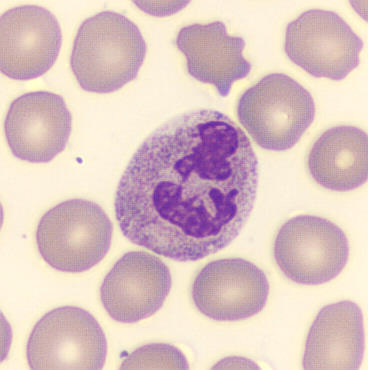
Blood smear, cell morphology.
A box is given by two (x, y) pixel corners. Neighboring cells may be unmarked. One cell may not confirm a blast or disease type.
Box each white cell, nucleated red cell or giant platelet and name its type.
Neutrophil: (112, 107)-(262, 264)